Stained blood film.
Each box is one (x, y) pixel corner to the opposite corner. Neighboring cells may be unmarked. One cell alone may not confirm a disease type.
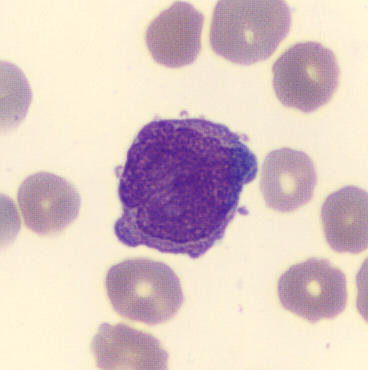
Acute promyelocytic leukemia (AML-M3) cell: (113, 112) to (258, 260)